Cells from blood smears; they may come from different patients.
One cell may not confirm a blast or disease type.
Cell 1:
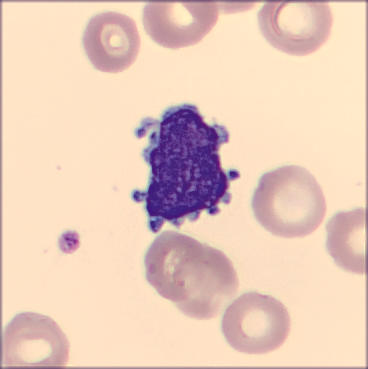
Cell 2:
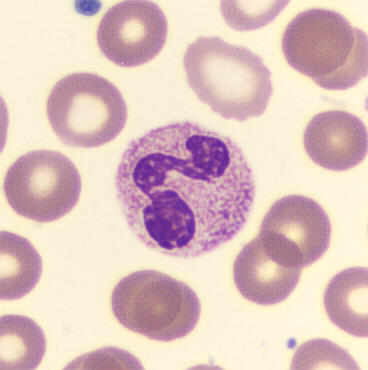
Cell 1: lymphoblast
Cell 2: neutrophil